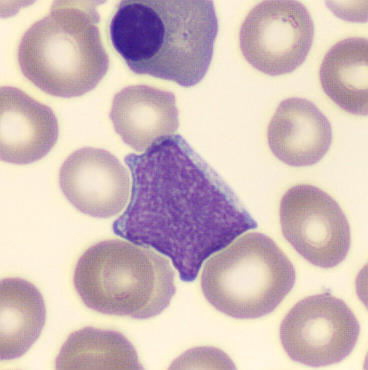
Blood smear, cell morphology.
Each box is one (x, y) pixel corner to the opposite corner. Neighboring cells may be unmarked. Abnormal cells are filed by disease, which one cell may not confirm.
Erythroblast: (98, 0) to (212, 96)
Undifferentiated blast: (113, 132) to (256, 284)